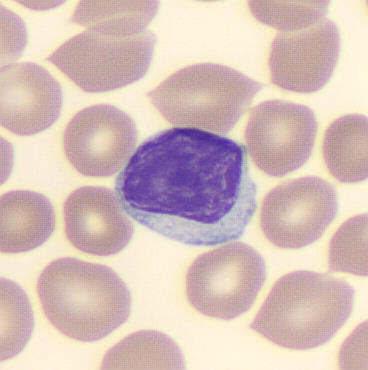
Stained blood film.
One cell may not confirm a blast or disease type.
Cell type: chronic lymphocytic leukemia cell.